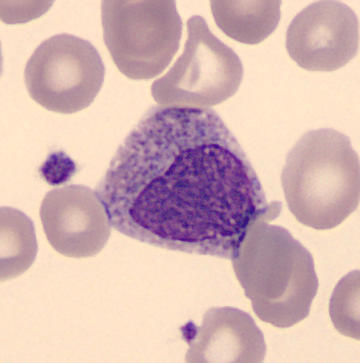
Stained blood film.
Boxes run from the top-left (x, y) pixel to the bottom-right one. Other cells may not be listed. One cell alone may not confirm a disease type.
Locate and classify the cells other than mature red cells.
Myelocyte: (97, 104) to (268, 258)